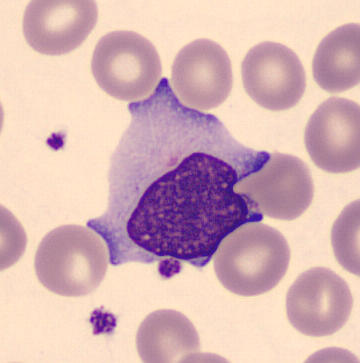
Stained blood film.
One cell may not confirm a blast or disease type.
Hyperbasophilic/activated lymphocyte.